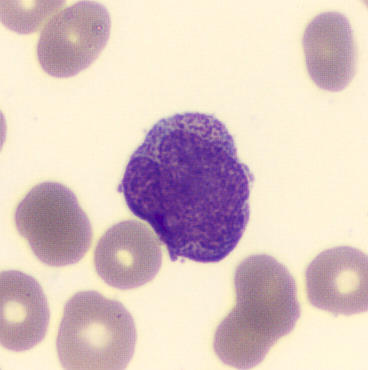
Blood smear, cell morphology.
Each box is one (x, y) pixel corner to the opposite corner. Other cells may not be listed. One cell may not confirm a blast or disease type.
(117, 108) to (257, 265): acute promyelocytic leukemia (AML-M3) cell